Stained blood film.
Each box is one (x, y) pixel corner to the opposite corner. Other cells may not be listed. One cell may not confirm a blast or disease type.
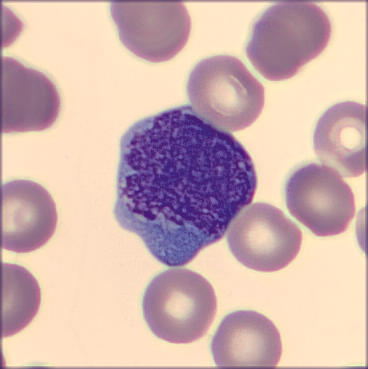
Lymphoblast: (112, 105) to (257, 265)